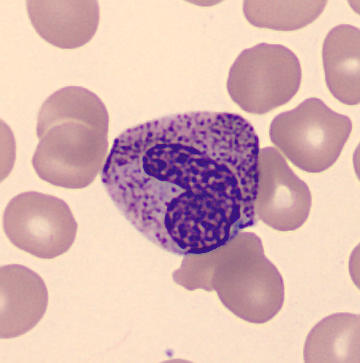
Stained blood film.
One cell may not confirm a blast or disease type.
Metamyelocyte.